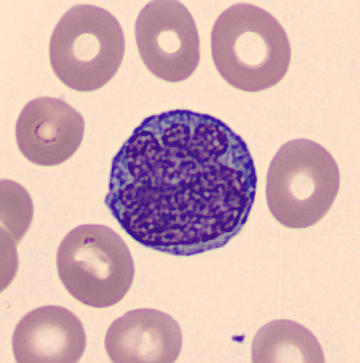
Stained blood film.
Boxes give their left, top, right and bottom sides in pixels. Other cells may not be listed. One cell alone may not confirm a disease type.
left=104, top=105, right=258, bottom=255: monoblast